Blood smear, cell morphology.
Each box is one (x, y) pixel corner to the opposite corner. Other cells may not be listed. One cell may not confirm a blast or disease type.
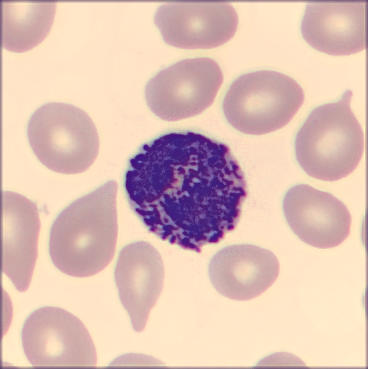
(121, 126) to (247, 253): basophil